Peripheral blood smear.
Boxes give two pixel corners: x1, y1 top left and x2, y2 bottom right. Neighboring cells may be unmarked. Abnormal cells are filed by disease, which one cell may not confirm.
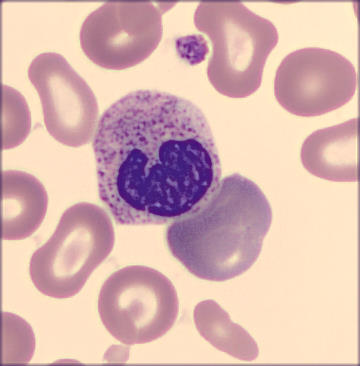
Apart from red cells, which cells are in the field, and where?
Neutrophil: x1=90 y1=86 x2=221 y2=226